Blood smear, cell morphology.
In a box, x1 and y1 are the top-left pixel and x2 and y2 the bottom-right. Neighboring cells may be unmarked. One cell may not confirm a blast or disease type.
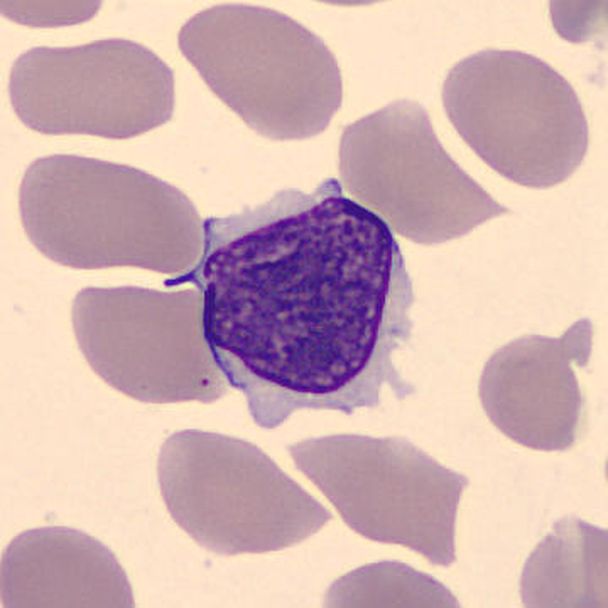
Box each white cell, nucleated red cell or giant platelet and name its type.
Marginal zone lymphoma cell: x1=201 y1=178 x2=417 y2=429